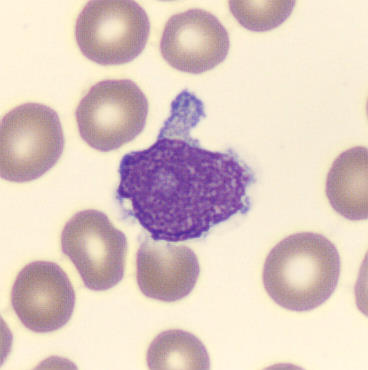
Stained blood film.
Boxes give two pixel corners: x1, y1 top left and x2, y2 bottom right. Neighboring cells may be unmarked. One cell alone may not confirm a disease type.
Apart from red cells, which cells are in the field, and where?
Undifferentiated blast: x1=114 y1=118 x2=256 y2=244